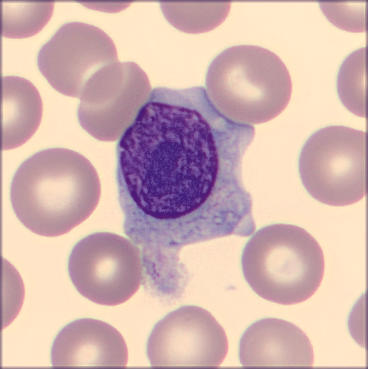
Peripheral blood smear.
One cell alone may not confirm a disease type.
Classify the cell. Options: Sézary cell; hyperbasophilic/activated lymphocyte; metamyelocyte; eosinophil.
Hyperbasophilic/activated lymphocyte.